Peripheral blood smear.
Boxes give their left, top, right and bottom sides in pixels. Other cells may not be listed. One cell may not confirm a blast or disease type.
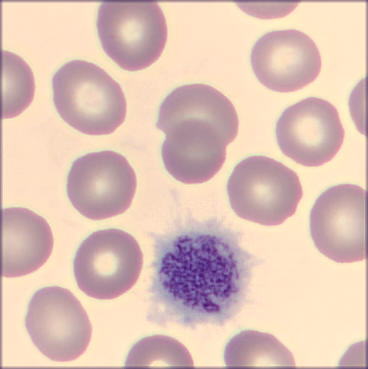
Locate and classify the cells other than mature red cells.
Giant platelet: left=146, top=223, right=251, bottom=330